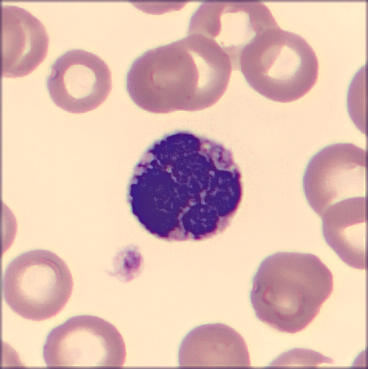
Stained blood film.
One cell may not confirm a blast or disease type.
The cell is a basophil.